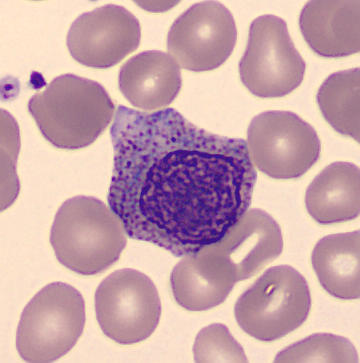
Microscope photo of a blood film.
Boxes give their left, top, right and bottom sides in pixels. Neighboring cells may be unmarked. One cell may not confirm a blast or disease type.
Myelocyte: left=106, top=102, right=258, bottom=257